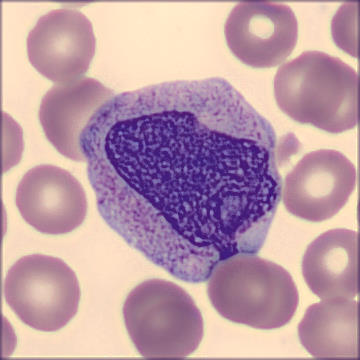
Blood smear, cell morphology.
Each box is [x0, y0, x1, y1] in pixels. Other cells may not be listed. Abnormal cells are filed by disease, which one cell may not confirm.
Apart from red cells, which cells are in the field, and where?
Acute promyelocytic leukemia (AML-M3) cell: [81, 76, 280, 282]